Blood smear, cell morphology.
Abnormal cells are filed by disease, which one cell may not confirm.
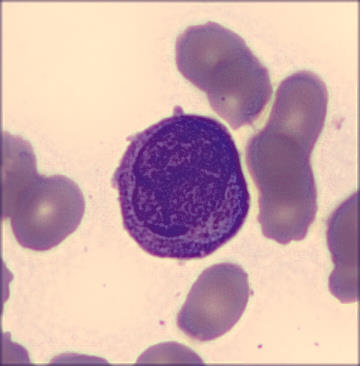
Classified as an acute promyelocytic leukemia (AML-M3) cell.